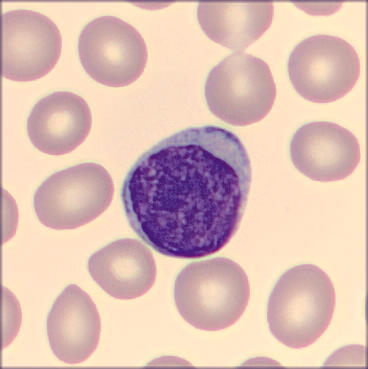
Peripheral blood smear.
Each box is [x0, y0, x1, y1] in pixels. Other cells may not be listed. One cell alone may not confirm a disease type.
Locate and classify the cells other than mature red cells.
Chronic lymphocytic leukemia cell: [120, 123, 253, 261]